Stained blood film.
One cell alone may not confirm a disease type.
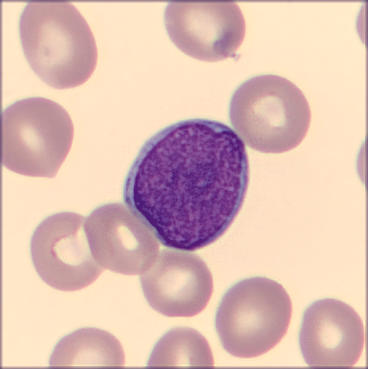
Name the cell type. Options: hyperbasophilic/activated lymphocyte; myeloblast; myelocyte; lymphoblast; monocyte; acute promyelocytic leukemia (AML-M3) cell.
This is a lymphoblast.